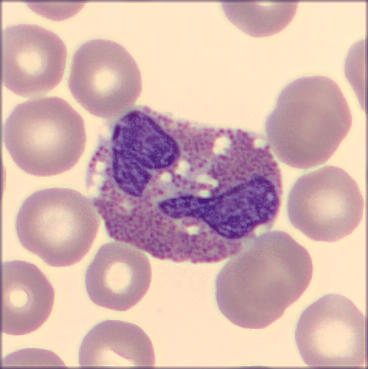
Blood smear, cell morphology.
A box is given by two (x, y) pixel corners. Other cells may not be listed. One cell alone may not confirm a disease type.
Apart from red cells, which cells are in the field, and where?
Eosinophil: (85, 103)-(279, 264)